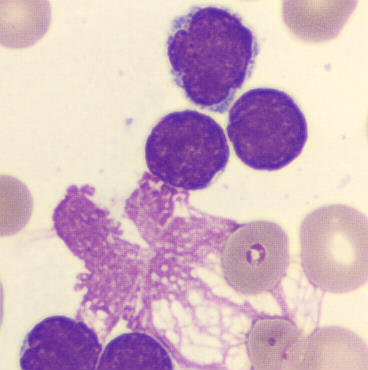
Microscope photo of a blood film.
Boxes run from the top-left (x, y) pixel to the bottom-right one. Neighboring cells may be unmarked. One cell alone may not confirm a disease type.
Lysed cell: (50, 207) to (275, 337)
Follicular lymphoma cell: (143, 107) to (230, 192)
Follicular lymphoma cell: (164, 3) to (260, 112)
Follicular lymphoma cell: (224, 82) to (309, 176)
4 cells are marked: follicular lymphoma cell (3) and lysed cell (1).